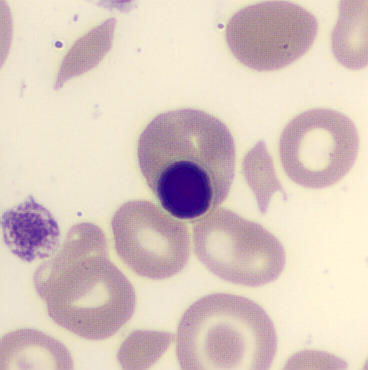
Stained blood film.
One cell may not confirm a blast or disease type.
This is an erythroblast.